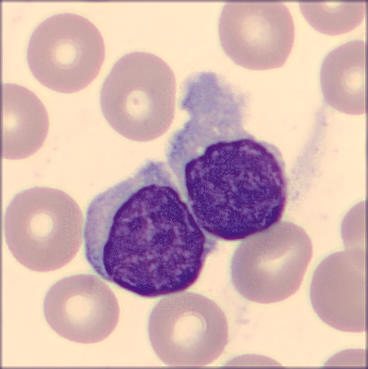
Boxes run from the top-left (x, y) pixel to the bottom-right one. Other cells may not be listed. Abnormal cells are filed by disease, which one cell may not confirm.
Stained blood film.
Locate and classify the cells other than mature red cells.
Chronic lymphocytic leukemia cell: (83, 160) to (209, 297)
Chronic lymphocytic leukemia cell: (168, 78) to (285, 245)